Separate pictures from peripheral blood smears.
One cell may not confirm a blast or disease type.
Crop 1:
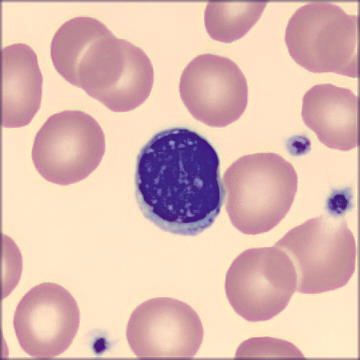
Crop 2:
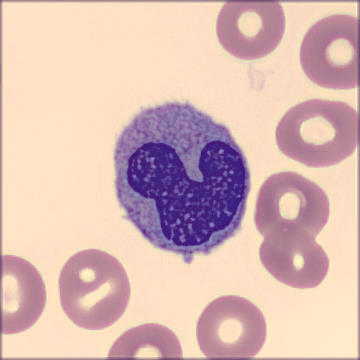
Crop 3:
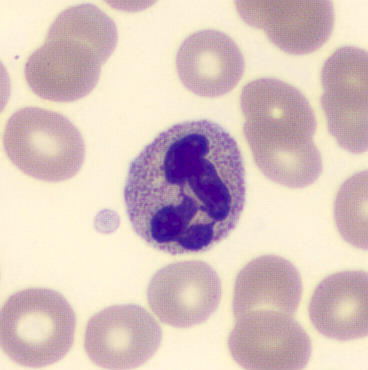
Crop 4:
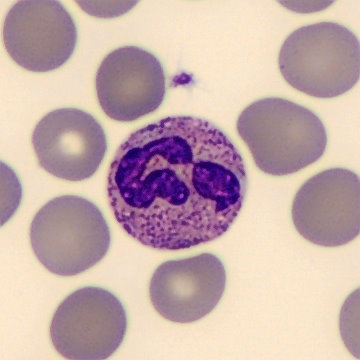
Crop 1: chronic lymphocytic leukemia cell
Crop 2: monocyte
Crop 3: neutrophil
Crop 4: neutrophil